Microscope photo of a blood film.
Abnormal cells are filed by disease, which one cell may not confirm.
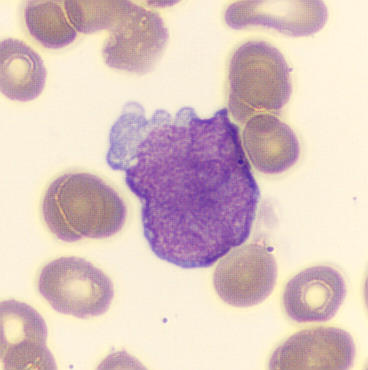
Classified as an acute promyelocytic leukemia (AML-M3) cell.